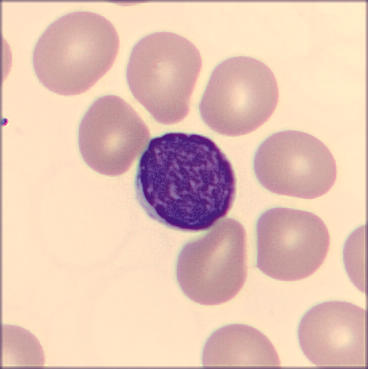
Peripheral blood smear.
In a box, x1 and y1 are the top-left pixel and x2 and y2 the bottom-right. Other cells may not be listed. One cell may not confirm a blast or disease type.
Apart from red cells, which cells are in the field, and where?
Lymphoblast: x1=134 y1=131 x2=236 y2=232